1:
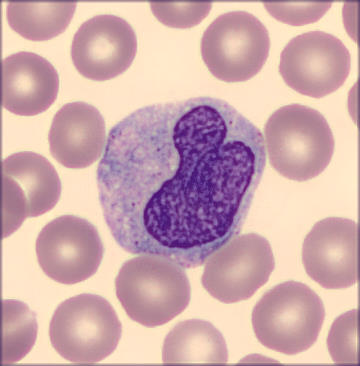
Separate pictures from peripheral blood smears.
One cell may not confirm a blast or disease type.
Monocyte.
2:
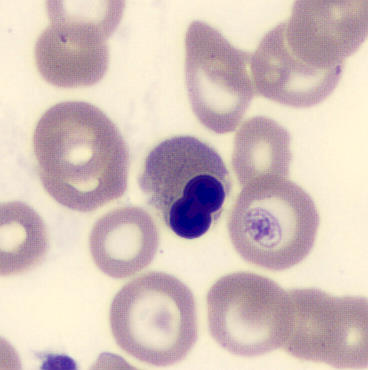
Erythroblast.